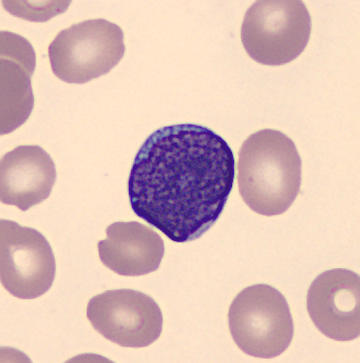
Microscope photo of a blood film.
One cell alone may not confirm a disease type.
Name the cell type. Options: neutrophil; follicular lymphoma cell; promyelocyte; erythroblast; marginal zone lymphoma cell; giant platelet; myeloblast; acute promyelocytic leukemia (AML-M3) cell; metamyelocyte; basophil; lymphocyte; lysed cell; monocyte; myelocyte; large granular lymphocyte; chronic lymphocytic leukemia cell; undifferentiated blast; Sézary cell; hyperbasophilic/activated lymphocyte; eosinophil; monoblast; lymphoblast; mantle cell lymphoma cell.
The cell is a lymphoblast.